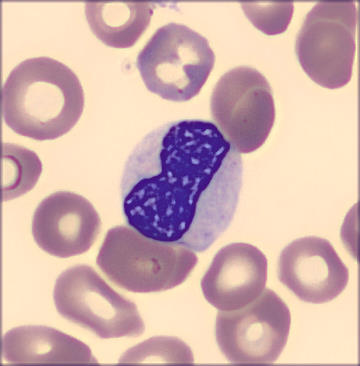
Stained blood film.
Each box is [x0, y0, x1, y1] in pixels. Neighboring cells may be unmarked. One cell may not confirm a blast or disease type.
Metamyelocyte: [118, 118, 245, 253]